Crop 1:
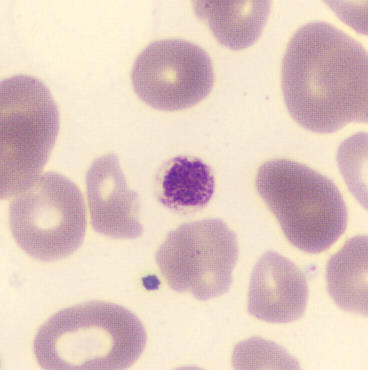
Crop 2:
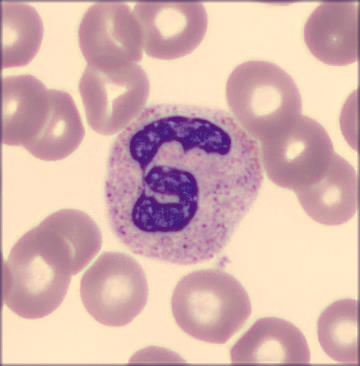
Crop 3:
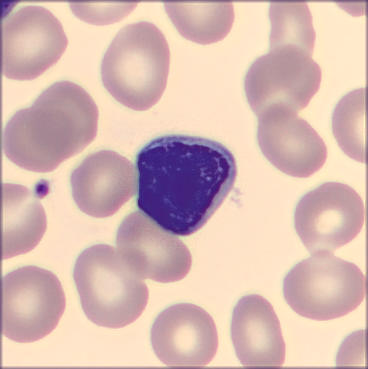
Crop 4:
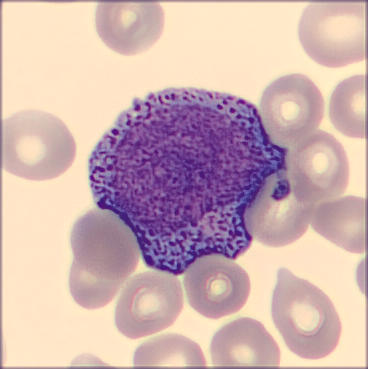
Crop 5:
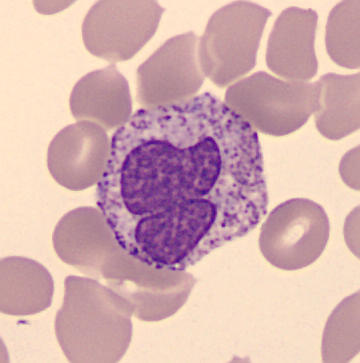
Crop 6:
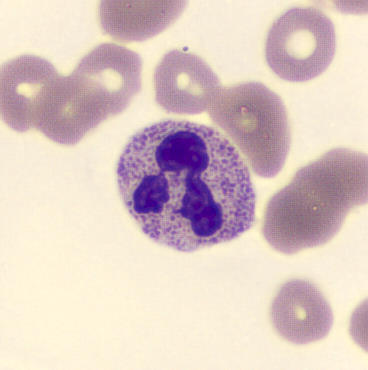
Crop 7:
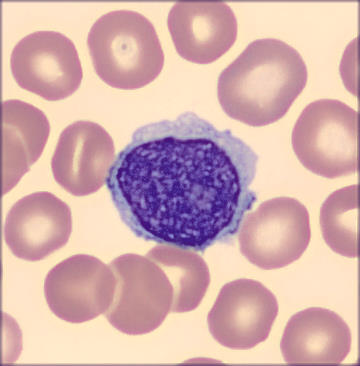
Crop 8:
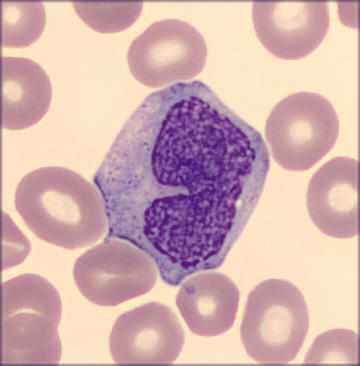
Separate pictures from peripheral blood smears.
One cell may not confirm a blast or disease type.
Crop 1: giant platelet
Crop 2: neutrophil
Crop 3: chronic lymphocytic leukemia cell
Crop 4: promyelocyte
Crop 5: metamyelocyte
Crop 6: neutrophil
Crop 7: marginal zone lymphoma cell
Crop 8: monocyte